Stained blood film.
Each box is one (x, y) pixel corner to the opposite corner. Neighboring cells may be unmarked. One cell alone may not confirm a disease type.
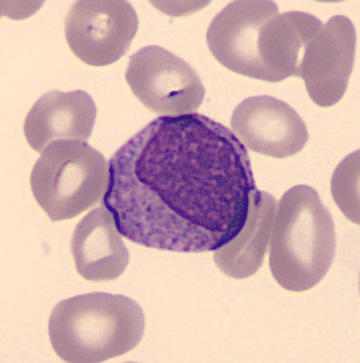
Myelocyte: (101, 112) to (266, 256)